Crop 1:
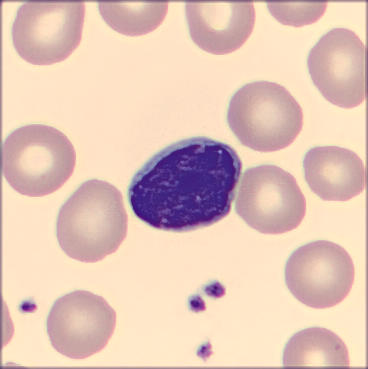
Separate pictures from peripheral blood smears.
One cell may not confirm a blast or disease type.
Chronic lymphocytic leukemia cell.
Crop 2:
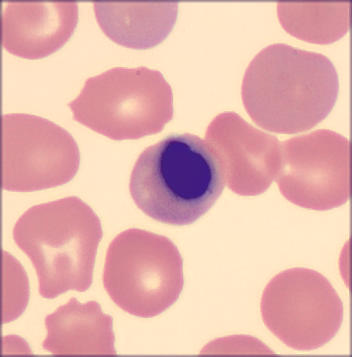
Erythroblast.
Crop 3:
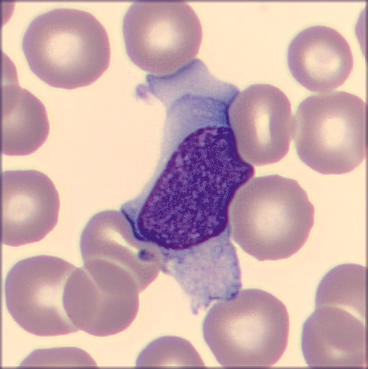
Hyperbasophilic/activated lymphocyte.